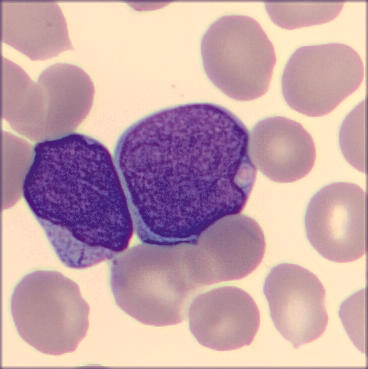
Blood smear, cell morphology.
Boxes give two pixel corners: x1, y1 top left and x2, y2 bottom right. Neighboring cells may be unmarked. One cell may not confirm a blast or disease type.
x1=20 y1=131 x2=133 y2=268: myeloblast
x1=114 y1=100 x2=257 y2=246: myeloblast